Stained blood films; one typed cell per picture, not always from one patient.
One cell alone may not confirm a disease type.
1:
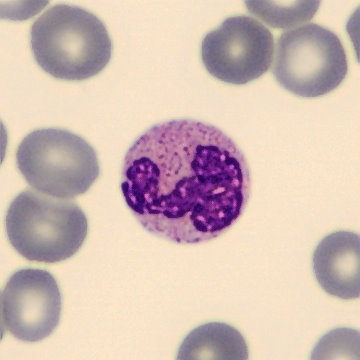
Neutrophil.
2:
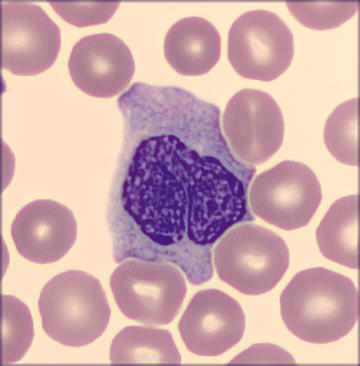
Monocyte.
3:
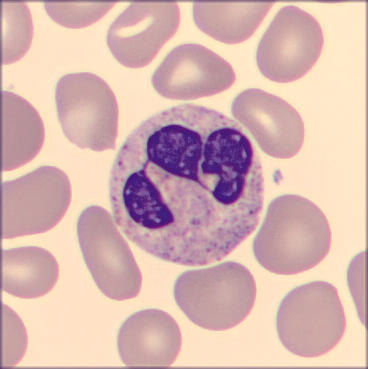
Neutrophil.
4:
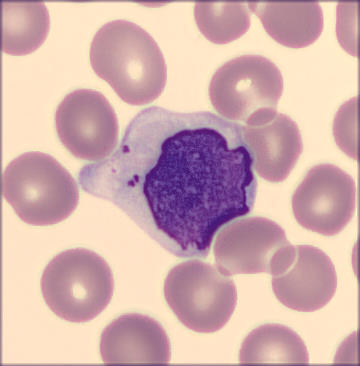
Large granular lymphocyte.
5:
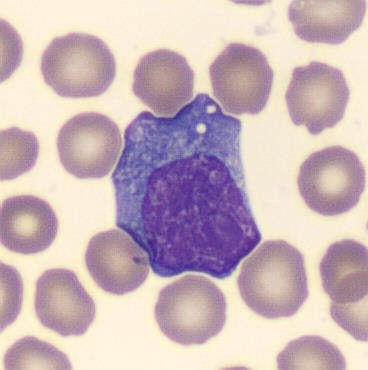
Hyperbasophilic/activated lymphocyte.
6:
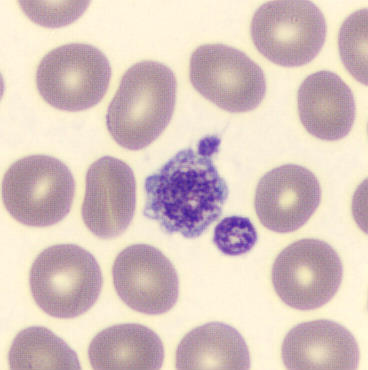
Giant platelet.